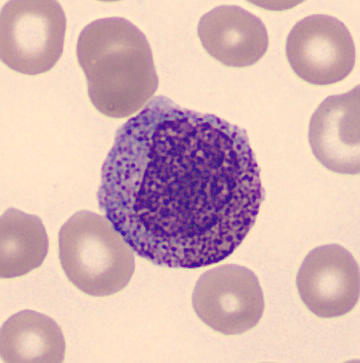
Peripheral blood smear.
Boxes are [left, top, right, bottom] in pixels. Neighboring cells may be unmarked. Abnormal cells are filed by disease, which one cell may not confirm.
[94, 96, 266, 270]: promyelocyte